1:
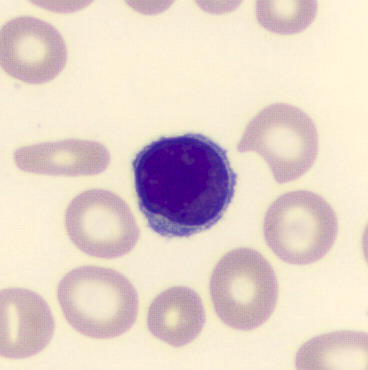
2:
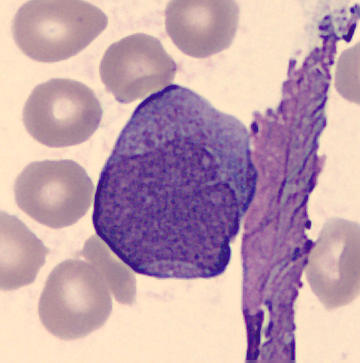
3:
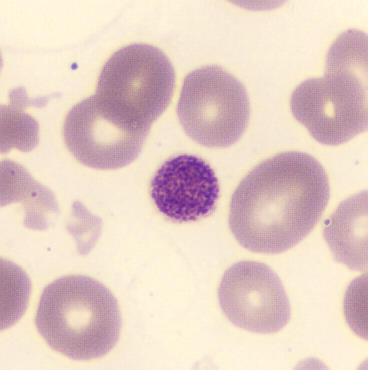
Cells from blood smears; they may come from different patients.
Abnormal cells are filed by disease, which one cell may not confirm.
1: lymphocyte
2: acute promyelocytic leukemia (AML-M3) cell
3: giant platelet